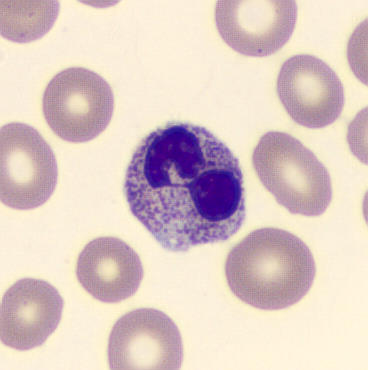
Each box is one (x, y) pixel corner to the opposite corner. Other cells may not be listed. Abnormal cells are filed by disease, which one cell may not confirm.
Blood smear, cell morphology.
(121, 118) to (248, 254): neutrophil